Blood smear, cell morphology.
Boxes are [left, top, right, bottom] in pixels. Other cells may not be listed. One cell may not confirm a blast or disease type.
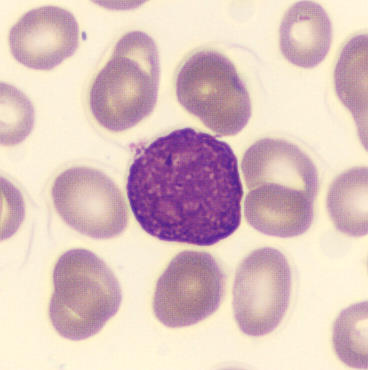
Lymphoblast: [125, 124, 246, 251]